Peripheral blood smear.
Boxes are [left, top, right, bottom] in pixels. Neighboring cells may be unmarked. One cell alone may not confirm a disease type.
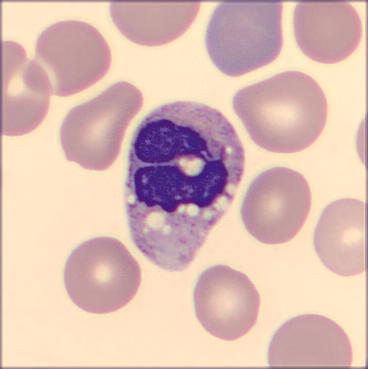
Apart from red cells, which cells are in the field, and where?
Neutrophil: [121, 101, 245, 272]